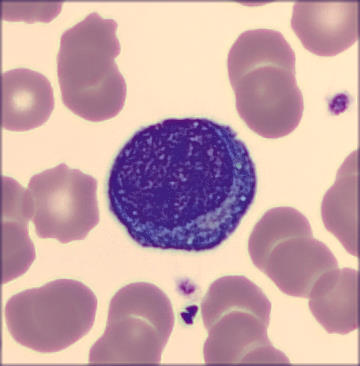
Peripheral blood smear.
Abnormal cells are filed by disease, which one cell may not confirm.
The cell is a hyperbasophilic/activated lymphocyte.